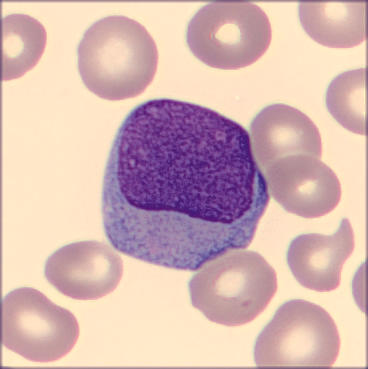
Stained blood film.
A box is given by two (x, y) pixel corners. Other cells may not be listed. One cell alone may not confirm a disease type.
(97, 97)-(272, 273): myeloblast